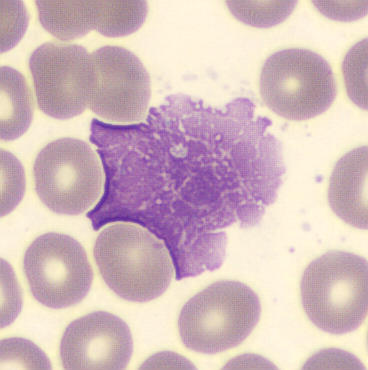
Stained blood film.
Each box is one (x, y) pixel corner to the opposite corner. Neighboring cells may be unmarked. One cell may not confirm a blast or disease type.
(85, 90) to (286, 282): lysed cell